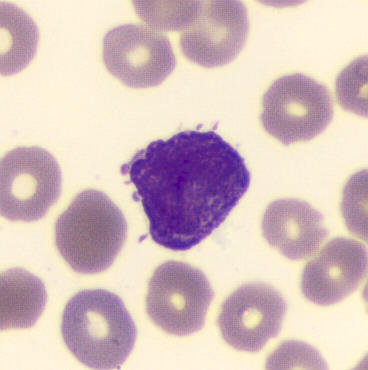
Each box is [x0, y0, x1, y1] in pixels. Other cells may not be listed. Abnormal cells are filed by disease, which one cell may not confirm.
Stained blood film.
Acute promyelocytic leukemia (AML-M3) cell: [123, 126, 252, 253]